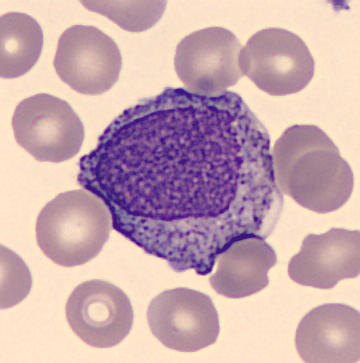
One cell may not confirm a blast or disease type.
Peripheral blood smear.
The cell is a promyelocyte.